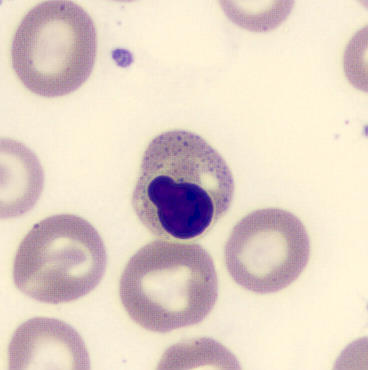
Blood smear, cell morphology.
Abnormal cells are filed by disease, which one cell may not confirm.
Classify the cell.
Erythroblast.